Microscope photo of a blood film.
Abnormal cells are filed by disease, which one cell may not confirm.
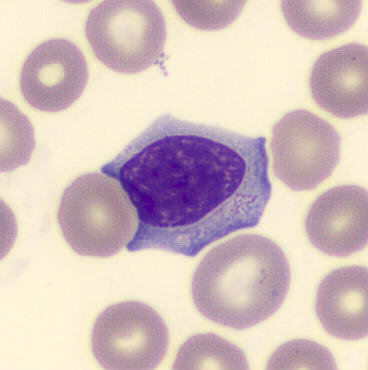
The cell is a hyperbasophilic/activated lymphocyte.